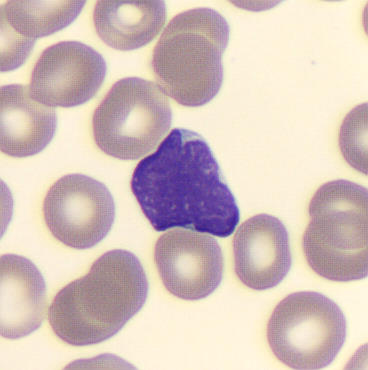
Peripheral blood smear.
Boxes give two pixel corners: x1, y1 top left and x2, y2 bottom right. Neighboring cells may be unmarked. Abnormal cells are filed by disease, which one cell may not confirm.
Follicular lymphoma cell: x1=130 y1=123 x2=242 y2=242